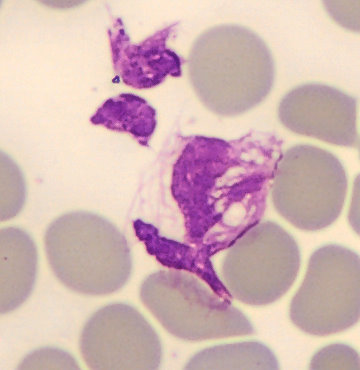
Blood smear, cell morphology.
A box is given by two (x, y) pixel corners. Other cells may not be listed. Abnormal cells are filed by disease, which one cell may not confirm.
Lysed cell: (125, 129)-(279, 272)